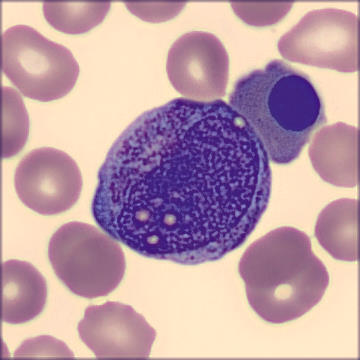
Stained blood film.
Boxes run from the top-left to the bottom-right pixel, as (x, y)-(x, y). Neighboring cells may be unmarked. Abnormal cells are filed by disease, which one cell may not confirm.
Acute promyelocytic leukemia (AML-M3) cell: (89, 95)-(274, 268)